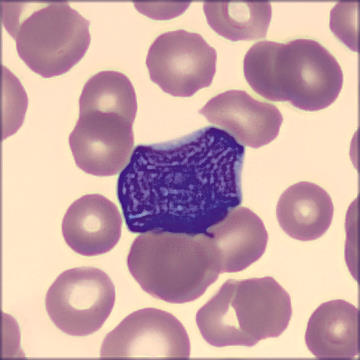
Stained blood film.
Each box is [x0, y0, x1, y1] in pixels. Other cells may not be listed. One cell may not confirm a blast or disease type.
Lymphoblast: [117, 124, 246, 236]